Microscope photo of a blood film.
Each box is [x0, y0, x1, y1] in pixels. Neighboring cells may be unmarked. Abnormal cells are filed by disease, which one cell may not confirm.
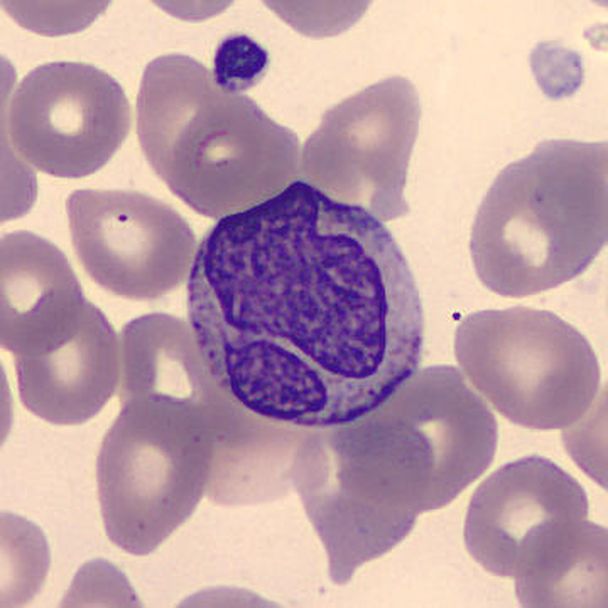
Monocyte: [186, 182, 427, 437]